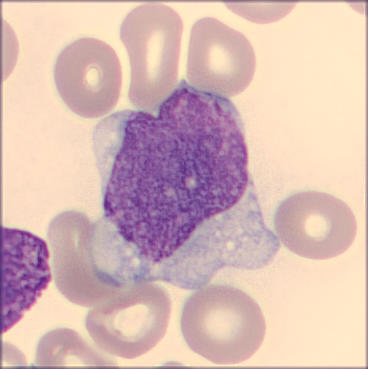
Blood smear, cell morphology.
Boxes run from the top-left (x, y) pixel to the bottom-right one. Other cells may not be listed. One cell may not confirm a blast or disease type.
(98, 82) to (276, 292): monoblast